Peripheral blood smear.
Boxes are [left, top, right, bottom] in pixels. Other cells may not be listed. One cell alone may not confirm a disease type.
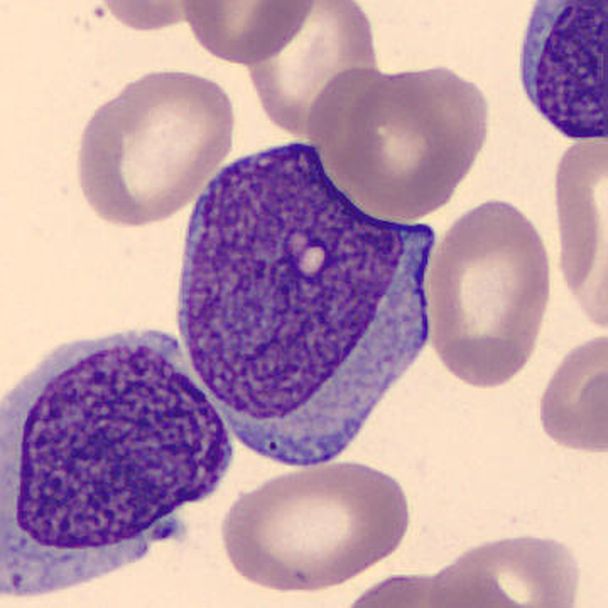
Myeloblast: [2, 336, 210, 536]
Myeloblast: [176, 142, 432, 469]